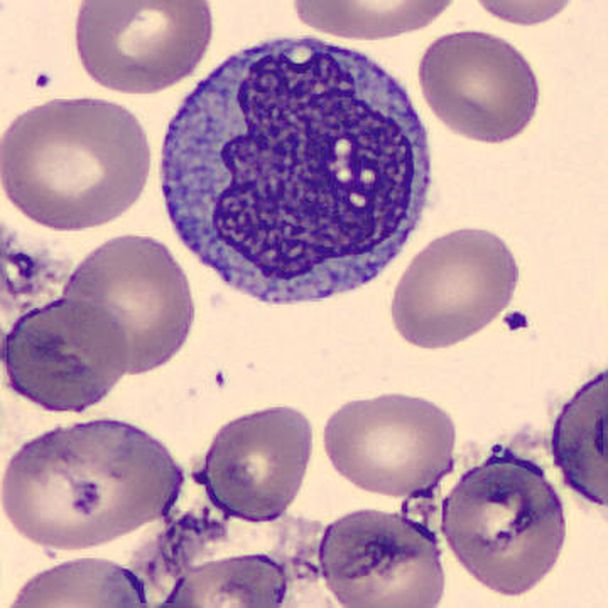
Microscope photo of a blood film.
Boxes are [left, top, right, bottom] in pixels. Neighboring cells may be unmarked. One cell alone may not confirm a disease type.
Monocyte: [156, 33, 434, 306]